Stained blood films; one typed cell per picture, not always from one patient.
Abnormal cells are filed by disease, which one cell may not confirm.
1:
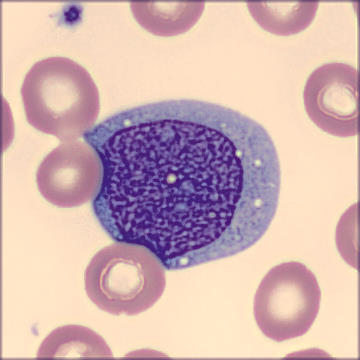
Undifferentiated blast.
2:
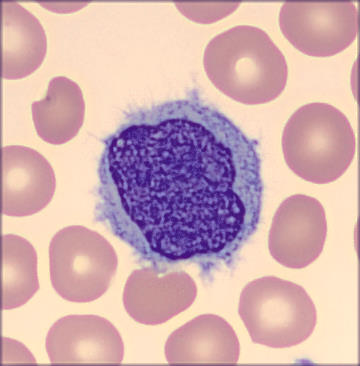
Marginal zone lymphoma cell.
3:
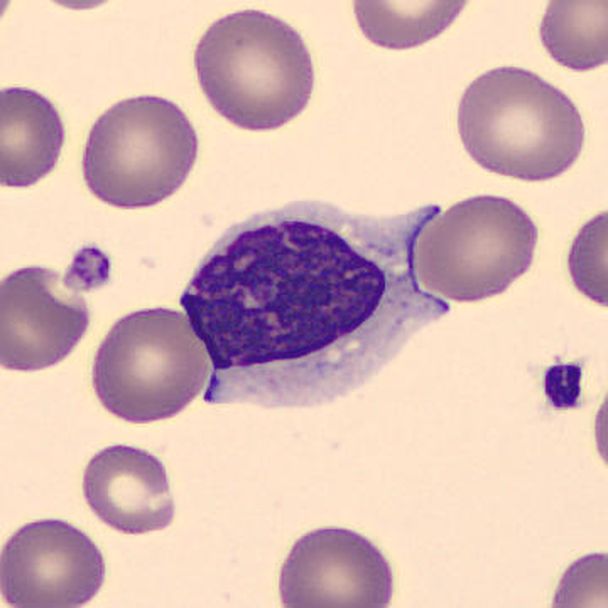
Marginal zone lymphoma cell.
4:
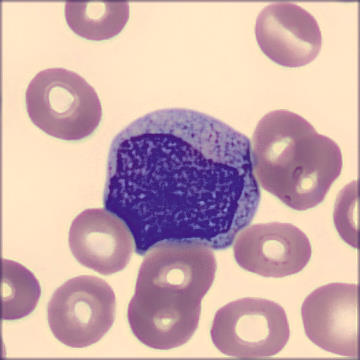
Acute promyelocytic leukemia (AML-M3) cell.
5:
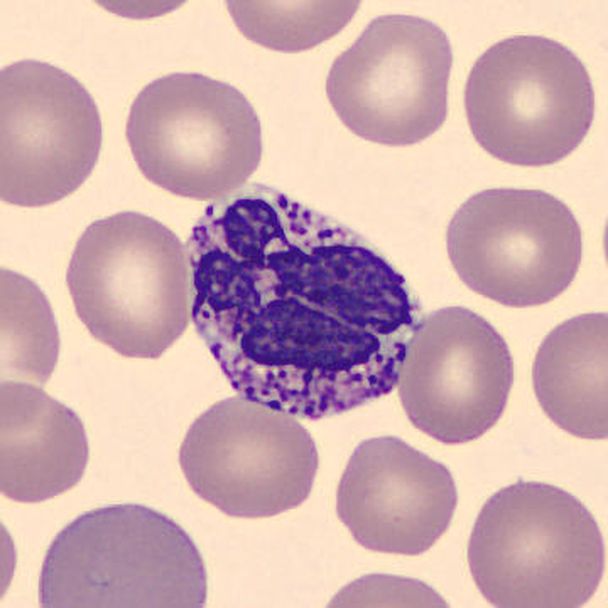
Basophil.
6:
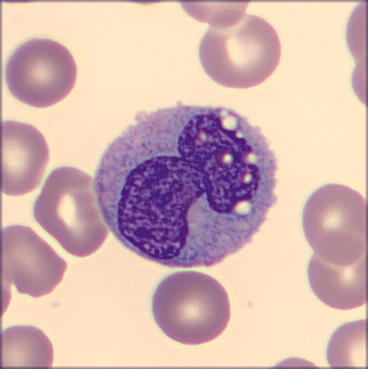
Monocyte.